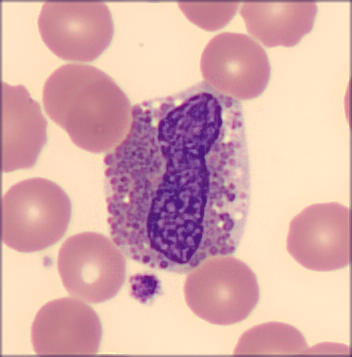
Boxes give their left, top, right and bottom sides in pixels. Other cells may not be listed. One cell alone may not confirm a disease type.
Peripheral blood smear.
left=103, top=78, right=251, bottom=274: eosinophil